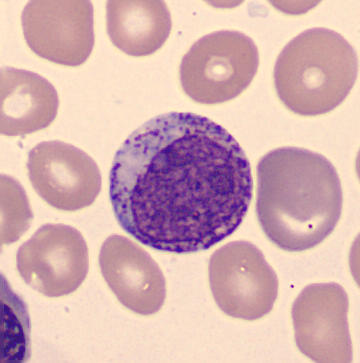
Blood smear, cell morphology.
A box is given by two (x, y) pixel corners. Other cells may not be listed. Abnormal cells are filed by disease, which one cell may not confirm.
(107, 110)-(254, 256): myelocyte